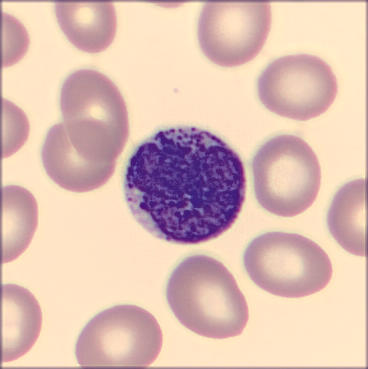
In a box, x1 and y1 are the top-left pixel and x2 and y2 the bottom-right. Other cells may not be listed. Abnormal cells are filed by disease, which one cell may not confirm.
Stained blood film.
Basophil: x1=121 y1=123 x2=248 y2=245